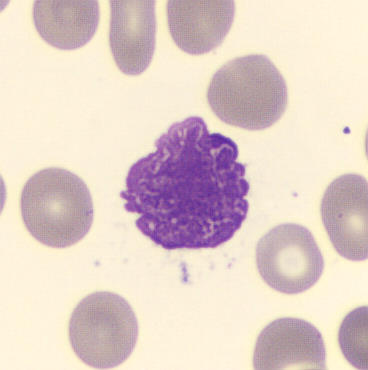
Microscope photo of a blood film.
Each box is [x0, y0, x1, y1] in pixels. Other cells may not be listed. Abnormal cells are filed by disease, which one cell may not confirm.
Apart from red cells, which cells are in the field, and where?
Lysed cell: [120, 114, 254, 255]